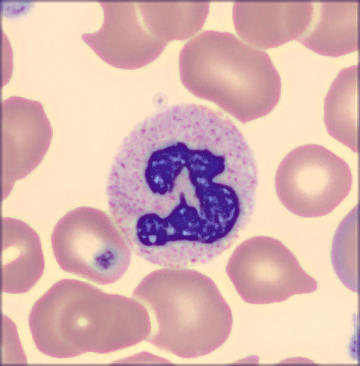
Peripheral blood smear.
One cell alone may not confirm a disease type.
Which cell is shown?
This is a neutrophil.